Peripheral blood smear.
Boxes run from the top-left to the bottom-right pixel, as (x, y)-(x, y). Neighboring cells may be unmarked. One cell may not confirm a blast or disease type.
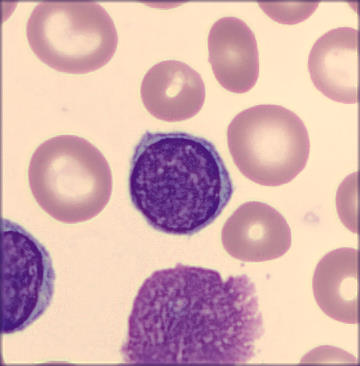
(122, 263)-(276, 366): lysed cell
(126, 129)-(232, 237): chronic lymphocytic leukemia cell